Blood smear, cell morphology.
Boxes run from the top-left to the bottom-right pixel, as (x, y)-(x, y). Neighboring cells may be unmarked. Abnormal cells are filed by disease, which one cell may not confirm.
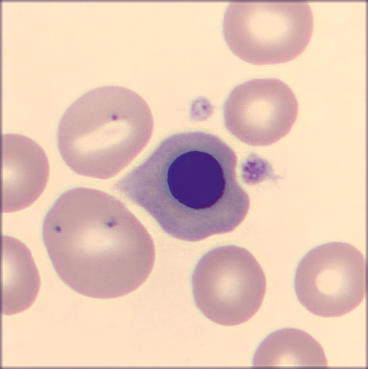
Erythroblast: (125, 130)-(249, 240)